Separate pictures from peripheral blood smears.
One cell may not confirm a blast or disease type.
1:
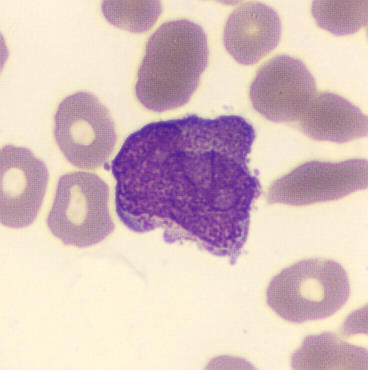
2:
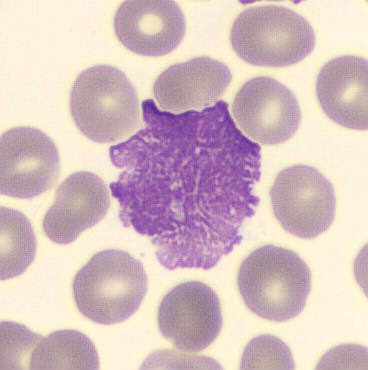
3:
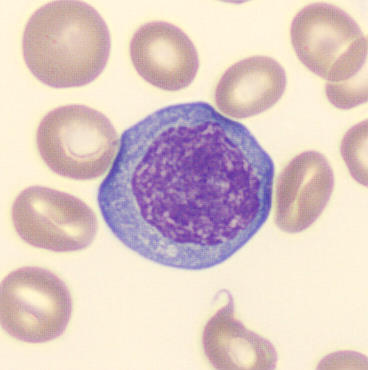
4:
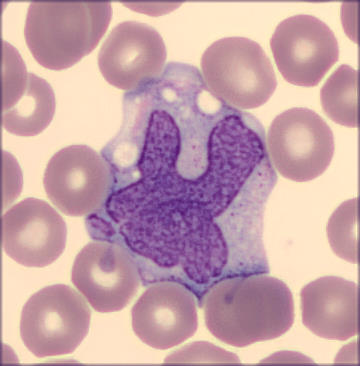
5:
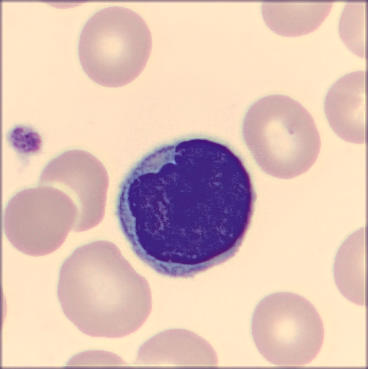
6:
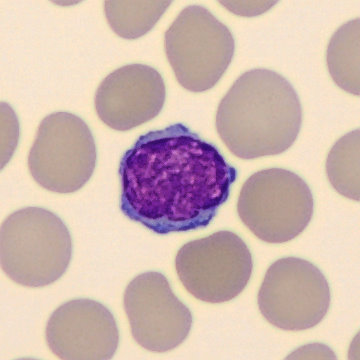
1: acute promyelocytic leukemia (AML-M3) cell
2: lysed cell
3: hyperbasophilic/activated lymphocyte
4: monocyte
5: Sézary cell
6: chronic lymphocytic leukemia cell